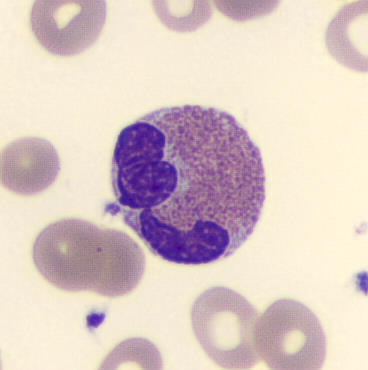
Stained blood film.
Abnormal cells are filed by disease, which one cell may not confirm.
Eosinophil.